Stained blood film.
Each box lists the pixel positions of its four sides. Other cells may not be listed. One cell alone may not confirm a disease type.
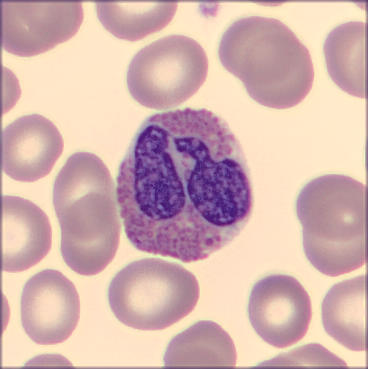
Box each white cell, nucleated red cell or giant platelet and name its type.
Eosinophil: left=112, top=107, right=253, bottom=263